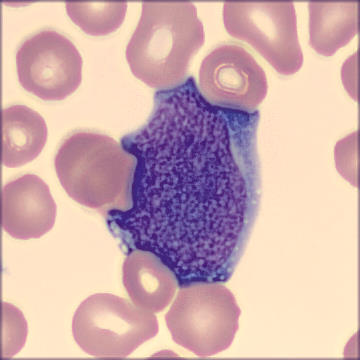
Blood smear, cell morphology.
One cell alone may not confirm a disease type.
Lymphoblast.